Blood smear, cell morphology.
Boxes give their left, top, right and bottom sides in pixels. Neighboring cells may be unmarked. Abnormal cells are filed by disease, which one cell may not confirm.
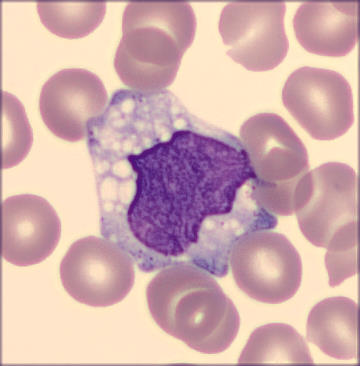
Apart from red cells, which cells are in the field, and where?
Monocyte: left=85, top=85, right=264, bottom=277